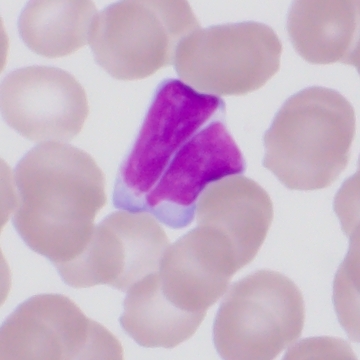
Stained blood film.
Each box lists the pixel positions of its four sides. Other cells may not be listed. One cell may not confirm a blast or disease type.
left=108, top=77, right=243, bottom=228: follicular lymphoma cell